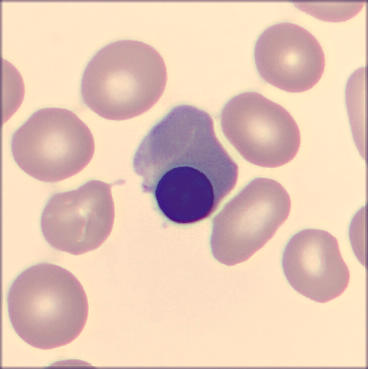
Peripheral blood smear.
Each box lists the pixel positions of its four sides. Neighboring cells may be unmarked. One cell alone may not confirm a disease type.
Erythroblast: left=133, top=103, right=236, bottom=224